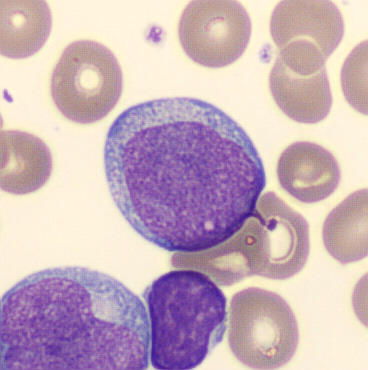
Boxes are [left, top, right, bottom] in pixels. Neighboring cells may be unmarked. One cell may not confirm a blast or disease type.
Microscope photo of a blood film.
Monoblast: [11, 263, 134, 370]
Monoblast: [99, 93, 267, 256]
Lymphocyte: [143, 263, 230, 350]
3 cells are marked: monoblast (2) and lymphocyte (1).